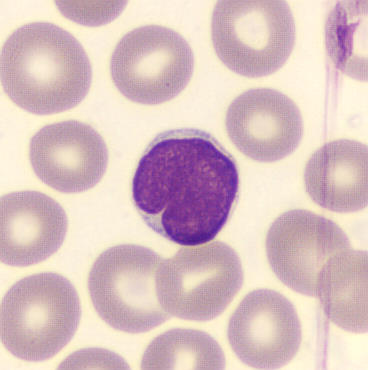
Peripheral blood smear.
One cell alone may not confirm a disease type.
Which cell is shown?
This is a mantle cell lymphoma cell.